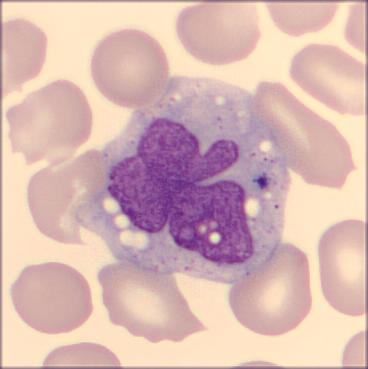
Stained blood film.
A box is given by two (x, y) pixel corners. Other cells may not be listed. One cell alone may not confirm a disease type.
Monocyte: (93, 73)-(288, 288)